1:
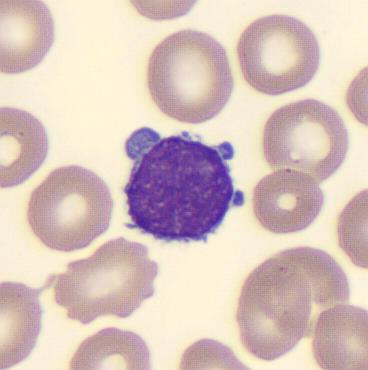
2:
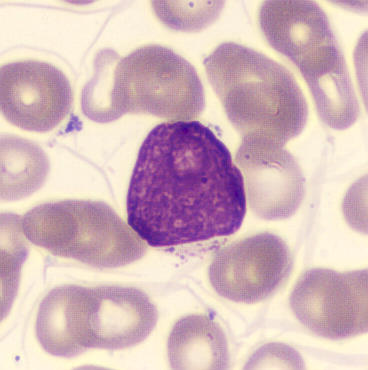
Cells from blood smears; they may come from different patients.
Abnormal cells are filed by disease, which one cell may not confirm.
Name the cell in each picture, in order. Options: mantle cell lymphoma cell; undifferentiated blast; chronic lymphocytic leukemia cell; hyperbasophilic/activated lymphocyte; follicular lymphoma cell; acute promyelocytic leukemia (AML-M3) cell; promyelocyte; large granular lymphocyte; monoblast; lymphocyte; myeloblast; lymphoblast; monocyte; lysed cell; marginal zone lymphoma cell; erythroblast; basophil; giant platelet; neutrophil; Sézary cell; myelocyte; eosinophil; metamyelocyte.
1: marginal zone lymphoma cell
2: lymphoblast